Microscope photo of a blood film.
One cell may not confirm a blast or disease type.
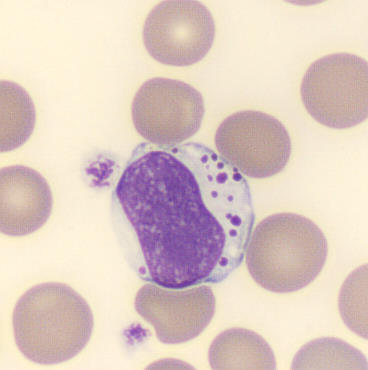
Cell type: large granular lymphocyte.